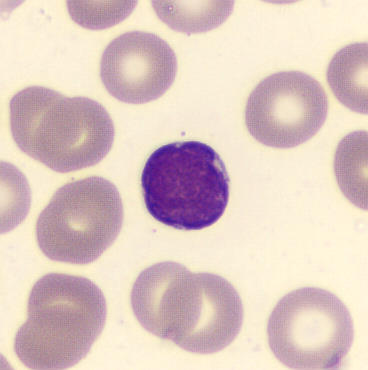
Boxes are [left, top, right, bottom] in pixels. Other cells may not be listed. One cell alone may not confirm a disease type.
Blood smear, cell morphology.
Mantle cell lymphoma cell: [133, 138, 224, 234]